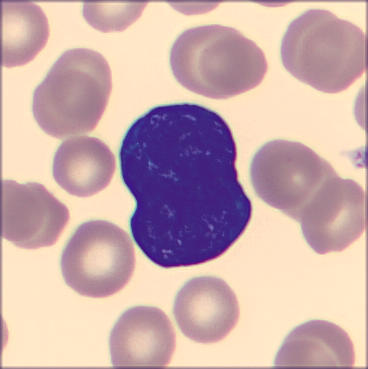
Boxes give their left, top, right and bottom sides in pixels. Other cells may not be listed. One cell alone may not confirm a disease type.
Stained blood film.
Lymphoblast: left=118, top=103, right=253, bottom=268